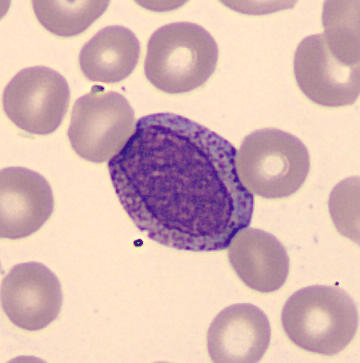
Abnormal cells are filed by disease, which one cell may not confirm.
Peripheral blood smear.
Myelocyte.